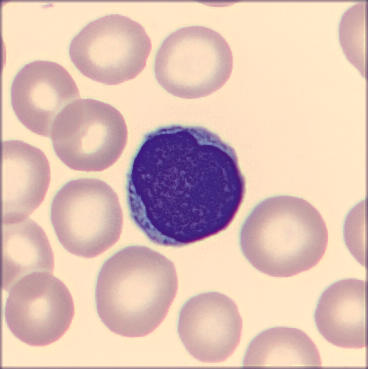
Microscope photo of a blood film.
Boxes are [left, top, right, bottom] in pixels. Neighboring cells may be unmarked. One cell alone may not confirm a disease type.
Sézary cell: [124, 122, 246, 247]